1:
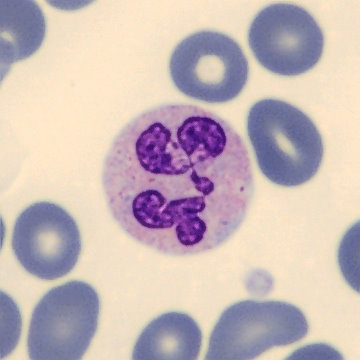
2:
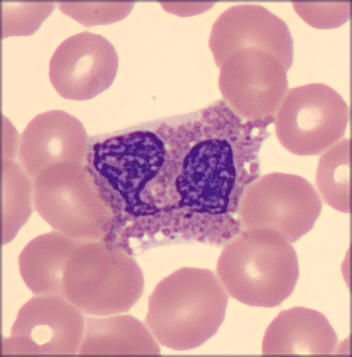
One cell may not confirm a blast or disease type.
Stained blood films; one typed cell per picture, not always from one patient.
1: neutrophil
2: eosinophil